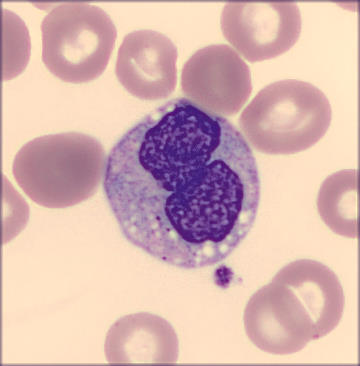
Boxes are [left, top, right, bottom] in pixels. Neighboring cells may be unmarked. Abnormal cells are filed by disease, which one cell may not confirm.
Microscope photo of a blood film.
[101, 98, 261, 270]: monocyte